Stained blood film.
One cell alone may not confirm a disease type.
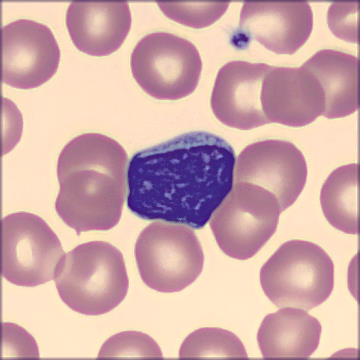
The cell is a chronic lymphocytic leukemia cell.